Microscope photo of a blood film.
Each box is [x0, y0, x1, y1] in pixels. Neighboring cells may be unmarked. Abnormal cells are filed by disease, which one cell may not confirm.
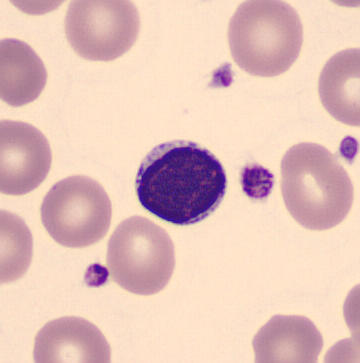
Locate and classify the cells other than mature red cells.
Chronic lymphocytic leukemia cell: [133, 138, 228, 225]